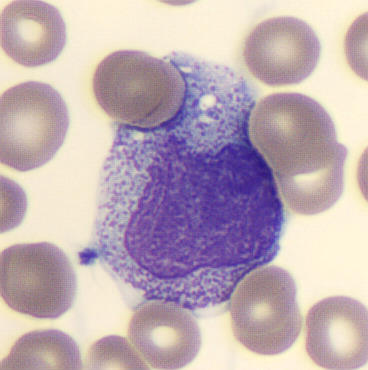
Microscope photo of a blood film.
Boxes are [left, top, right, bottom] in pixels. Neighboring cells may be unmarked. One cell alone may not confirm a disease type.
[86, 41, 291, 321]: promyelocyte